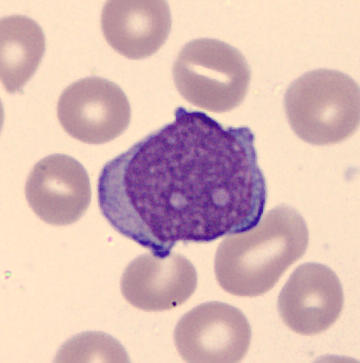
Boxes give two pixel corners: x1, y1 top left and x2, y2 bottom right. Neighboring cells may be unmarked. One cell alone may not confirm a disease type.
Blood smear, cell morphology.
x1=95 y1=105 x2=269 y2=251: lymphoblast